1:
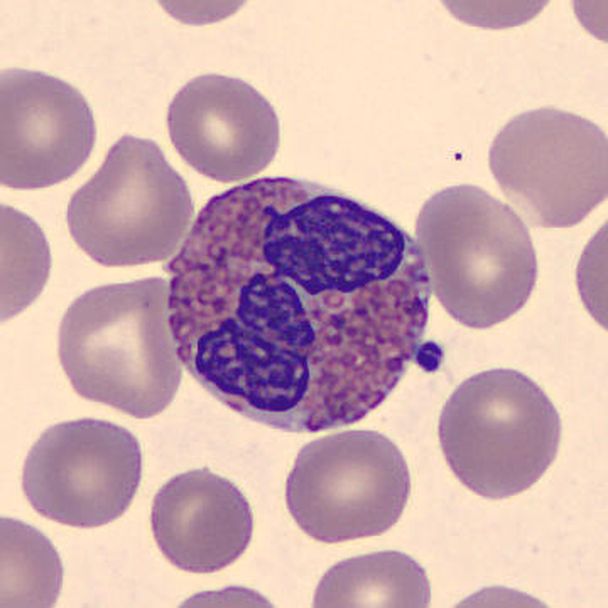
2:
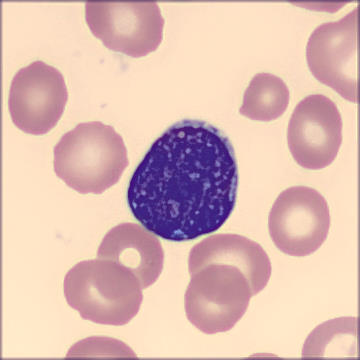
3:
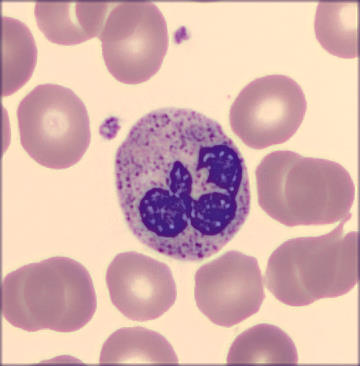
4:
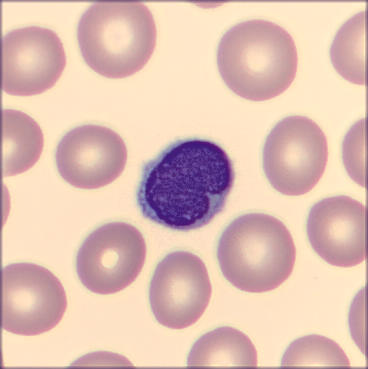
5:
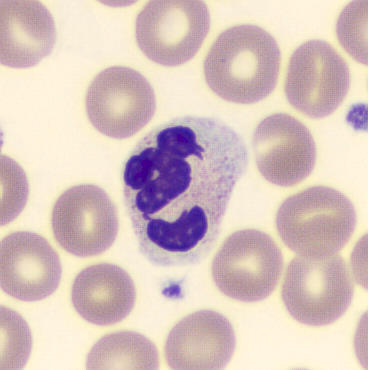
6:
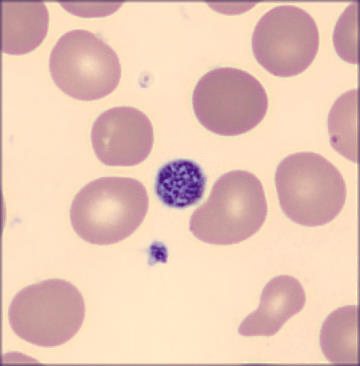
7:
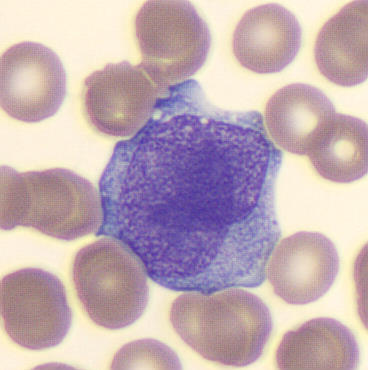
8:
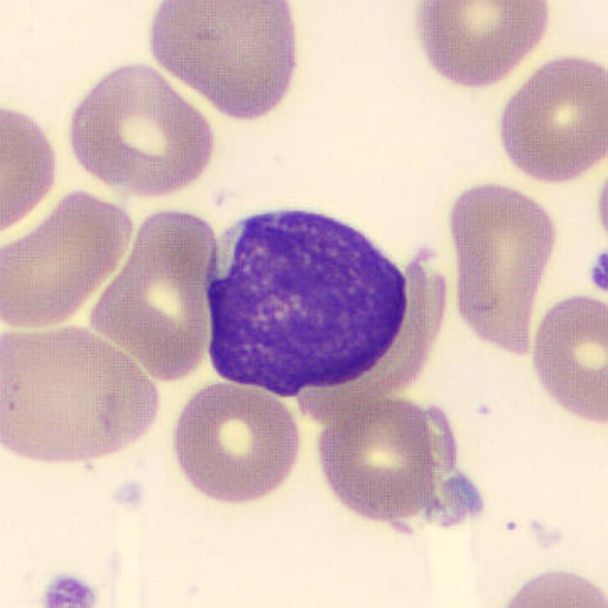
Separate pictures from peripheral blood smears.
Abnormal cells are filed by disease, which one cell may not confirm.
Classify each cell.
1: eosinophil
2: undifferentiated blast
3: neutrophil
4: lymphocyte
5: neutrophil
6: giant platelet
7: monoblast
8: undifferentiated blast